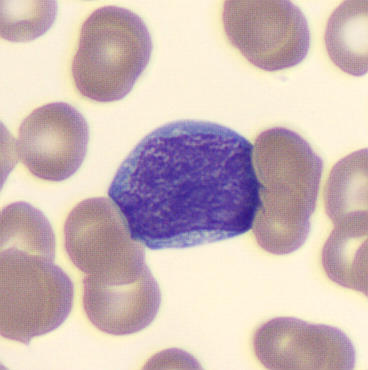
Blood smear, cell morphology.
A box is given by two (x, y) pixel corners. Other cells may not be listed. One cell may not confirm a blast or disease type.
(106, 114)-(265, 252): mantle cell lymphoma cell